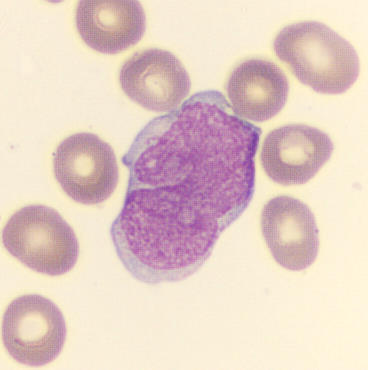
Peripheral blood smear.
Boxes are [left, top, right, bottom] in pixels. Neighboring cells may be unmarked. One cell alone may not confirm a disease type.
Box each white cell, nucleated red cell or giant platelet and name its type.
Acute promyelocytic leukemia (AML-M3) cell: [110, 88, 260, 288]